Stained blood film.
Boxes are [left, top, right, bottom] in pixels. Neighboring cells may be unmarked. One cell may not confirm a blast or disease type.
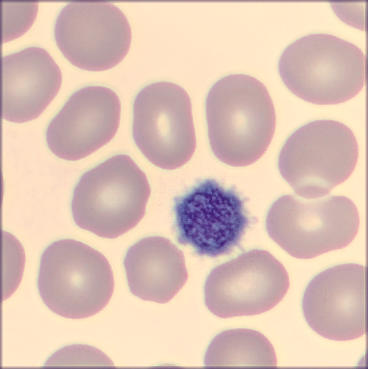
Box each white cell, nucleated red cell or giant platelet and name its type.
Giant platelet: [170, 178, 249, 258]